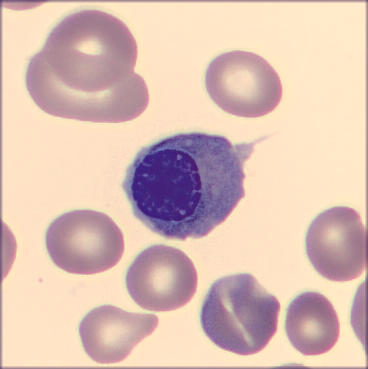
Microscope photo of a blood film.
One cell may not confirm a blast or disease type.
Erythroblast.